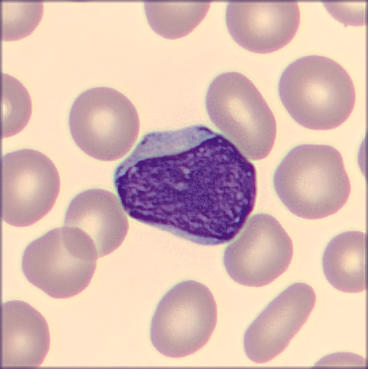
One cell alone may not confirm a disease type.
Stained blood film.
This is a chronic lymphocytic leukemia cell.